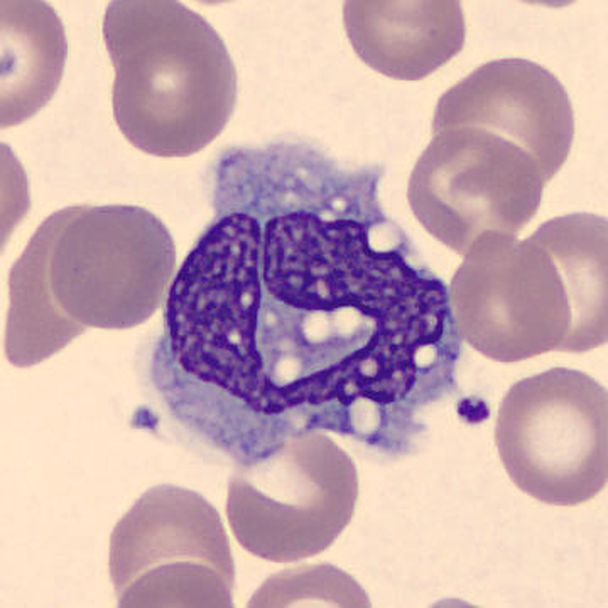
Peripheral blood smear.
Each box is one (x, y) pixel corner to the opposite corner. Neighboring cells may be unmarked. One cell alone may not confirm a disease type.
Monocyte: (146, 135) to (455, 471)